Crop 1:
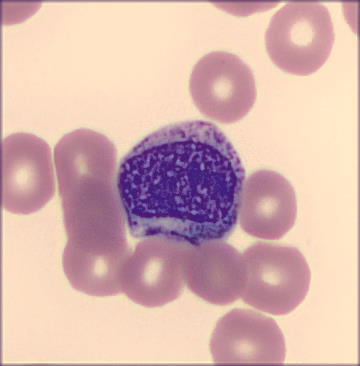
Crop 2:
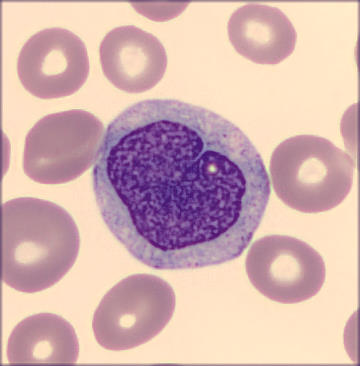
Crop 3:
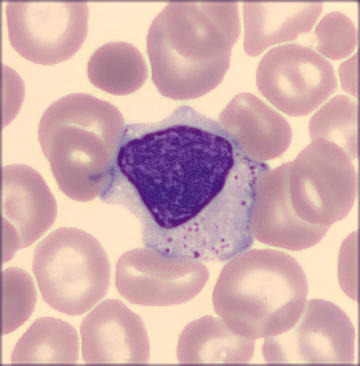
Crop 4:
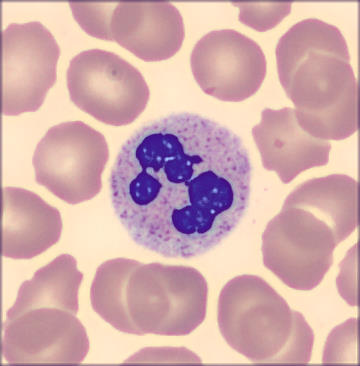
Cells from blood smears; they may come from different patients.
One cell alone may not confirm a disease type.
Crop 1: myelocyte
Crop 2: monocyte
Crop 3: large granular lymphocyte
Crop 4: neutrophil